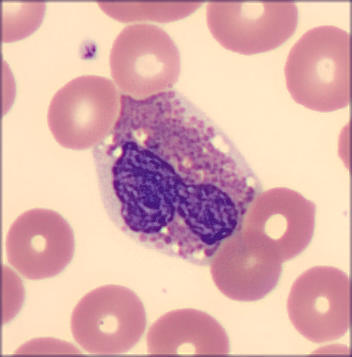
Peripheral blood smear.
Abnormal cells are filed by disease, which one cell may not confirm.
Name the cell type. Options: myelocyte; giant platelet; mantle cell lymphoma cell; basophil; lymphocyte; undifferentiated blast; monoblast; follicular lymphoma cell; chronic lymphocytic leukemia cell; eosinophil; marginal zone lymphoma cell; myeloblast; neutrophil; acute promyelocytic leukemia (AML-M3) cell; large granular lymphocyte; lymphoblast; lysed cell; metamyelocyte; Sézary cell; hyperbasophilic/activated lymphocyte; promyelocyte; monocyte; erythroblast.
Eosinophil.